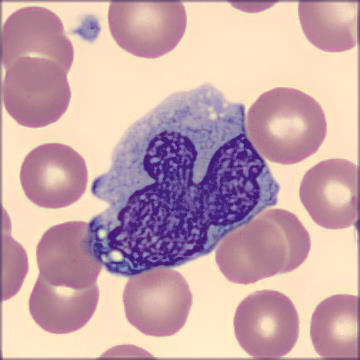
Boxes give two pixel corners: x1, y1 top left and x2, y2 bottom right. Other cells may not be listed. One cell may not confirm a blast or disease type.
Stained blood film.
Monocyte: x1=88 y1=84 x2=276 y2=280